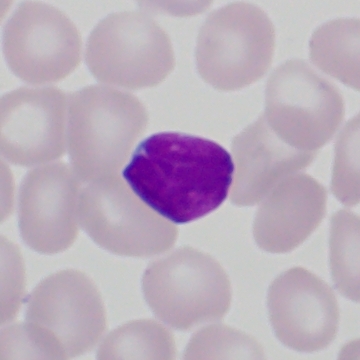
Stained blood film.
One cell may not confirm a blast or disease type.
The cell is a follicular lymphoma cell.